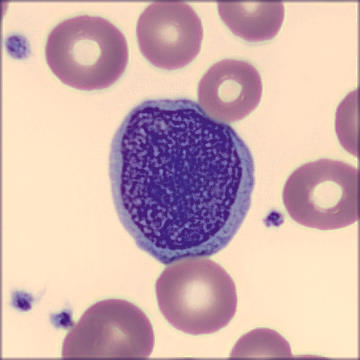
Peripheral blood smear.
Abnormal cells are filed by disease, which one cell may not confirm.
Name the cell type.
This is a myeloblast.